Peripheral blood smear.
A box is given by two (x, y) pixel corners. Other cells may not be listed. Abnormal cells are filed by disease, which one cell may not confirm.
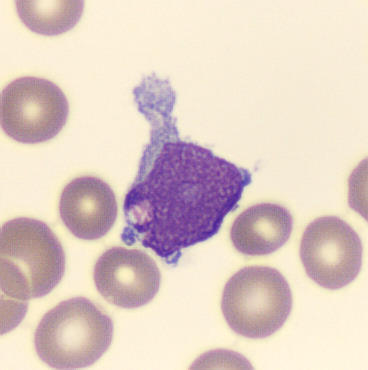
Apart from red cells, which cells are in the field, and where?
Undifferentiated blast: (121, 134)-(251, 267)